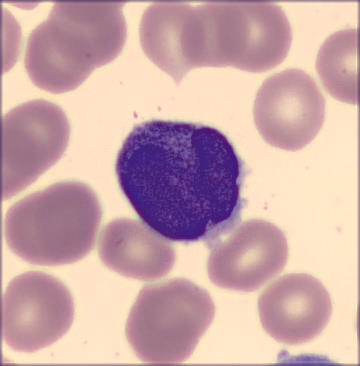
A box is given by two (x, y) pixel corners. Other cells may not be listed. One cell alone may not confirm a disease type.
Blood smear, cell morphology.
Acute promyelocytic leukemia (AML-M3) cell: (113, 117)-(245, 243)